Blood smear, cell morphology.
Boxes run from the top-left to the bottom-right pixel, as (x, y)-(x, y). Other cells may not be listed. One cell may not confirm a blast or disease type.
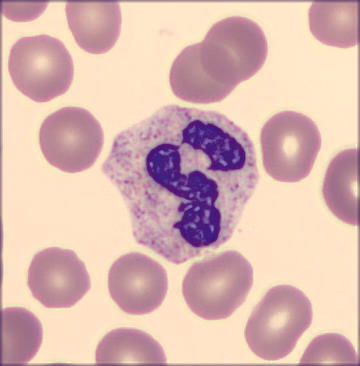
Neutrophil: (102, 104)-(259, 265)